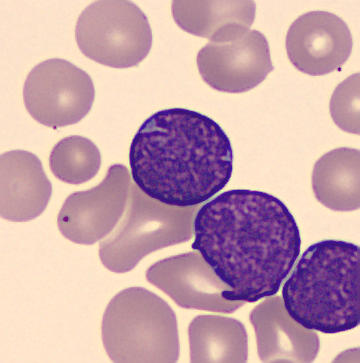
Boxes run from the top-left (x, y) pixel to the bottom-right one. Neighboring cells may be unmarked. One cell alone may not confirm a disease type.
Blood smear, cell morphology.
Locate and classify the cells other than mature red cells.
Lymphoblast: (127, 104) to (237, 208)
Lymphoblast: (192, 187) to (300, 301)
Lymphoblast: (285, 228) to (351, 346)
3 cells are marked: lymphoblast (3).